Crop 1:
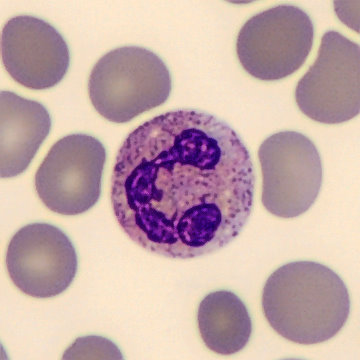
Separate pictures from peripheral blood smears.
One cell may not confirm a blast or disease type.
Neutrophil.
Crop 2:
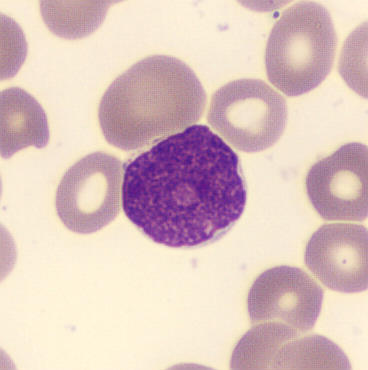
Myeloblast.
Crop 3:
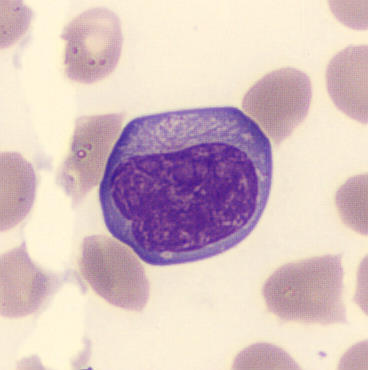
Hyperbasophilic/activated lymphocyte.
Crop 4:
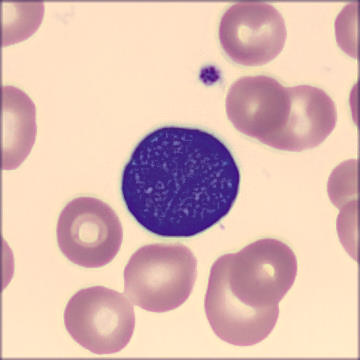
Acute promyelocytic leukemia (AML-M3) cell.
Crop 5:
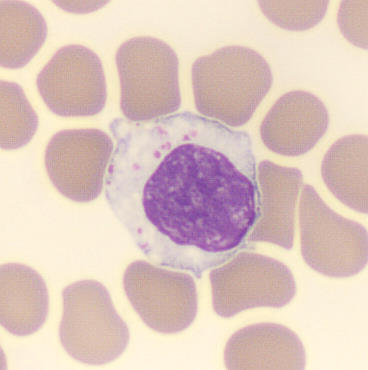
Large granular lymphocyte.
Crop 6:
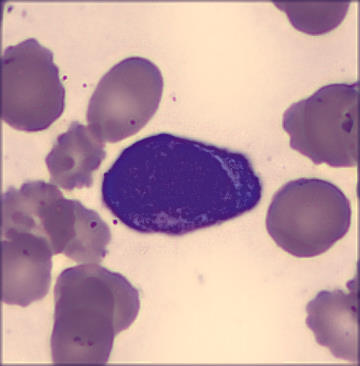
Acute promyelocytic leukemia (AML-M3) cell.